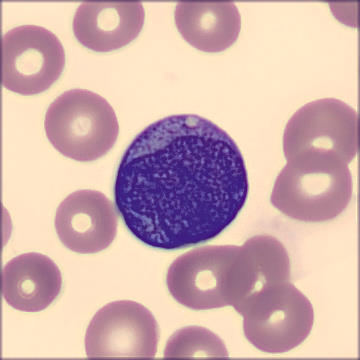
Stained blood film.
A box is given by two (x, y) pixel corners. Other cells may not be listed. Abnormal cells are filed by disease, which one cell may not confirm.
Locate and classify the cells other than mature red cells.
Acute promyelocytic leukemia (AML-M3) cell: (111, 113)-(250, 253)